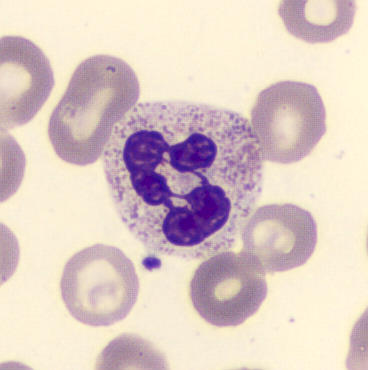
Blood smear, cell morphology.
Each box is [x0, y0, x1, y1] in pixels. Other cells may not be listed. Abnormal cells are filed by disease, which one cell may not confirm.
[101, 96, 264, 261]: neutrophil